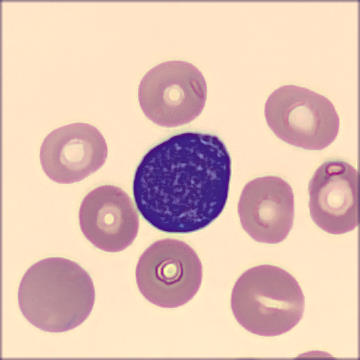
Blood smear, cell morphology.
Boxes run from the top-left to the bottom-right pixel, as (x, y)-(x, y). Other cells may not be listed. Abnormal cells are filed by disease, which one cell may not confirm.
(131, 129)-(233, 234): lymphoblast